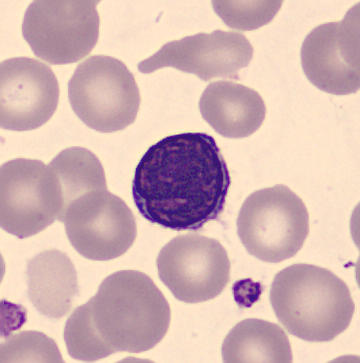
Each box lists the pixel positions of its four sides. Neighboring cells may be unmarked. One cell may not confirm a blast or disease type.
Blood smear, cell morphology.
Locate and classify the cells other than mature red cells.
Sézary cell: left=130, top=130, right=231, bottom=232